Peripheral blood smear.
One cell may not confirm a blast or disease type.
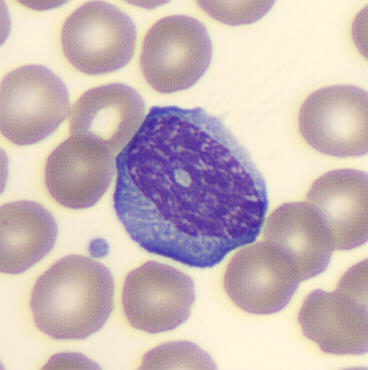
Hyperbasophilic/activated lymphocyte.